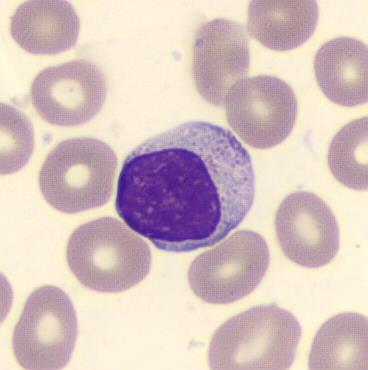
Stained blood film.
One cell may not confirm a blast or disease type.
This is a large granular lymphocyte.